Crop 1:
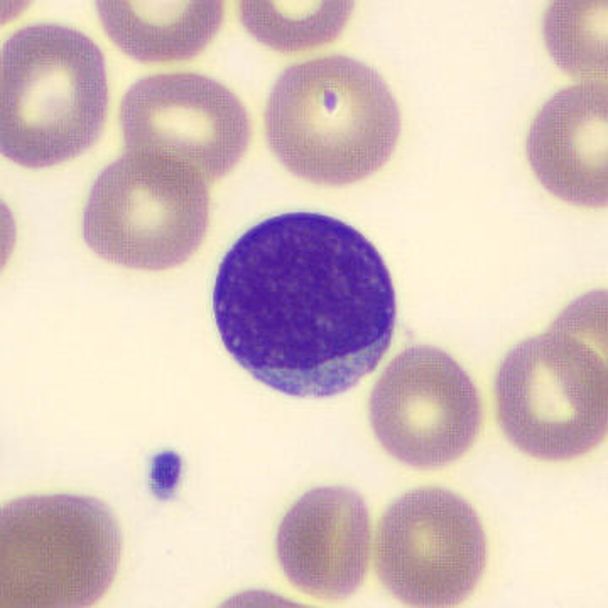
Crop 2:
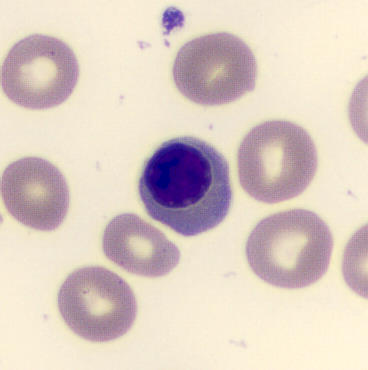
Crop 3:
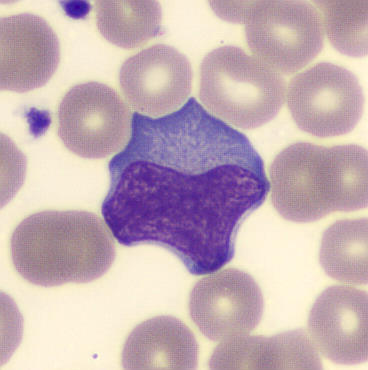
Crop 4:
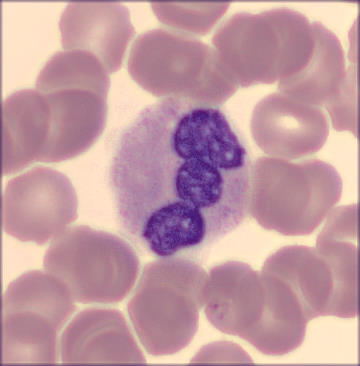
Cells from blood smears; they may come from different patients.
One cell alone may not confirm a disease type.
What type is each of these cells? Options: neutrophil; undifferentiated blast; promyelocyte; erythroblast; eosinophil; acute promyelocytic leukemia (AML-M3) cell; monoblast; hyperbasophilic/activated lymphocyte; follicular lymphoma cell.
Crop 1: undifferentiated blast
Crop 2: erythroblast
Crop 3: hyperbasophilic/activated lymphocyte
Crop 4: neutrophil